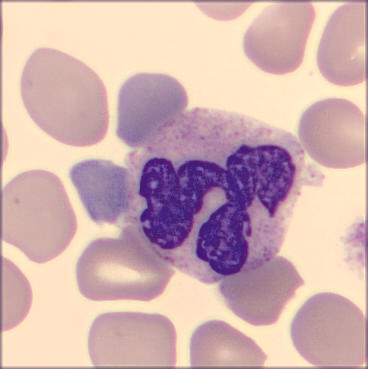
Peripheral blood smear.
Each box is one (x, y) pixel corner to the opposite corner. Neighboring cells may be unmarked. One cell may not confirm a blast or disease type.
(120, 105) to (307, 285): neutrophil